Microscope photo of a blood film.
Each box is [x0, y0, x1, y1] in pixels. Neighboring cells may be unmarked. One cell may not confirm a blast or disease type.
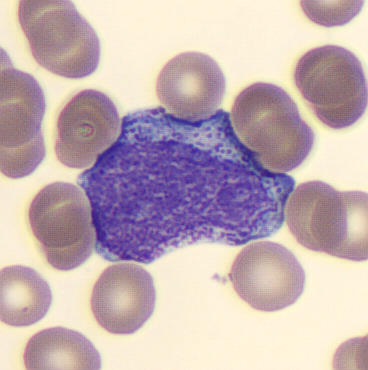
Large granular lymphocyte: [73, 98, 290, 264]